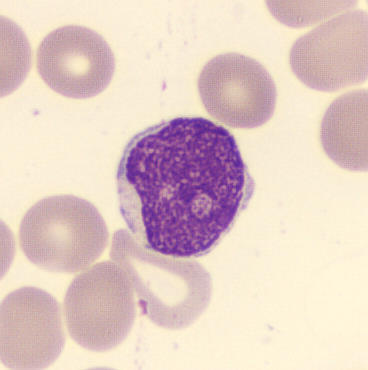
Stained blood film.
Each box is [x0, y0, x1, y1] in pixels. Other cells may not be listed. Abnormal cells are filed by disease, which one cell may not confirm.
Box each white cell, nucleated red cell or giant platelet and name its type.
Undifferentiated blast: [112, 115, 254, 262]